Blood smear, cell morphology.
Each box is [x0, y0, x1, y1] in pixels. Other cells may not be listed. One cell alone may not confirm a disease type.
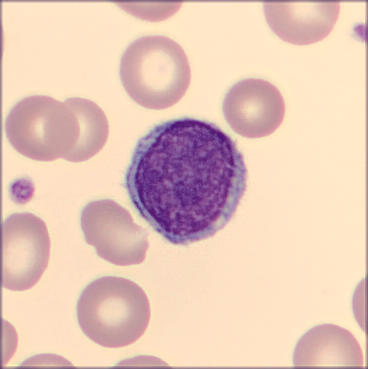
Marginal zone lymphoma cell: [123, 116, 248, 244]